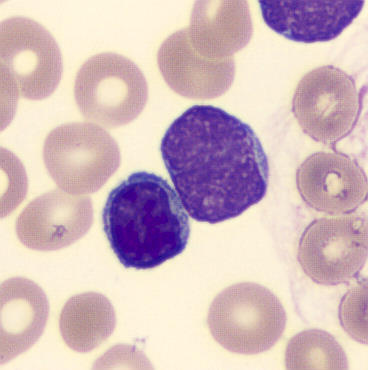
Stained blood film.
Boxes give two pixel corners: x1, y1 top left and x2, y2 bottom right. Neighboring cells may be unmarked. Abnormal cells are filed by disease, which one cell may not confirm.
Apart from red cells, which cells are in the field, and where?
Lymphocyte: x1=100 y1=169 x2=189 y2=270
Mantle cell lymphoma cell: x1=158 y1=100 x2=272 y2=223